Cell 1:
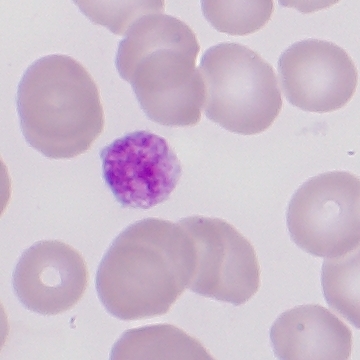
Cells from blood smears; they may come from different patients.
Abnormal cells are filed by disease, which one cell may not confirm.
Giant platelet.
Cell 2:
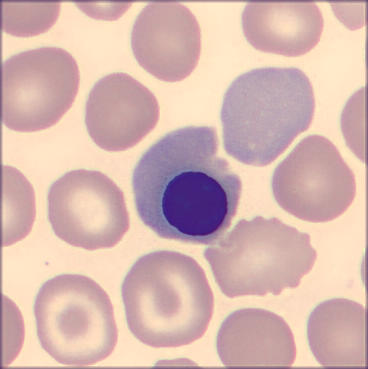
Erythroblast.
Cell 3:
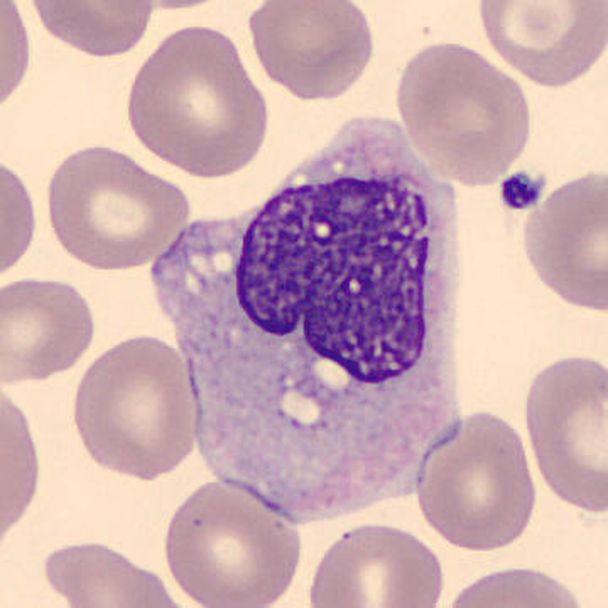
Monocyte.
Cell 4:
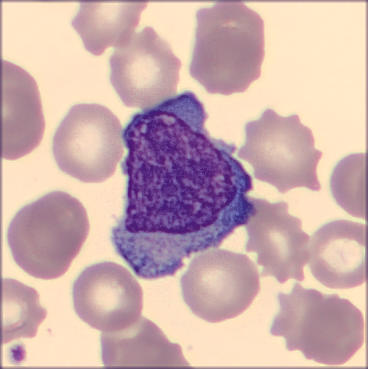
Hyperbasophilic/activated lymphocyte.